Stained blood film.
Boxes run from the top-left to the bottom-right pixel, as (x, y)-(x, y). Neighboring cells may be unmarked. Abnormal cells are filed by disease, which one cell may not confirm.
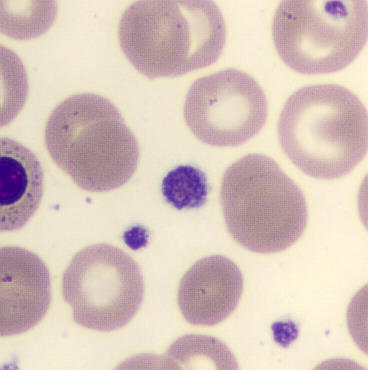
Giant platelet: (160, 140)-(205, 239)